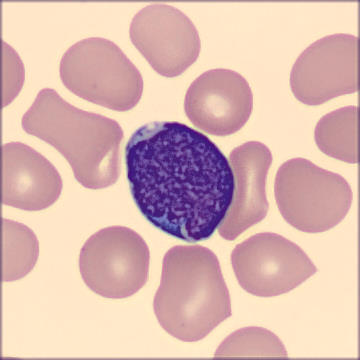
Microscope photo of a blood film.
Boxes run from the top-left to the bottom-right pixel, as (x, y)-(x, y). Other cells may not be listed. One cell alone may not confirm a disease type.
(124, 119)-(236, 242): undifferentiated blast